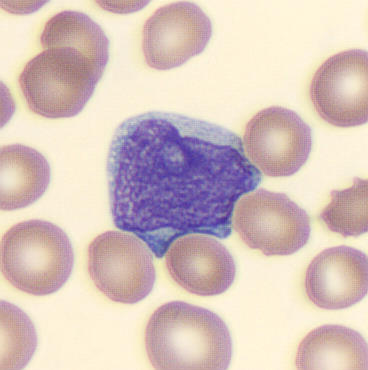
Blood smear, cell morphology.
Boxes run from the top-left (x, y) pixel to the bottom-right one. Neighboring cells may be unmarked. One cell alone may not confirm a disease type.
Lymphoblast: (101, 103) to (263, 258)